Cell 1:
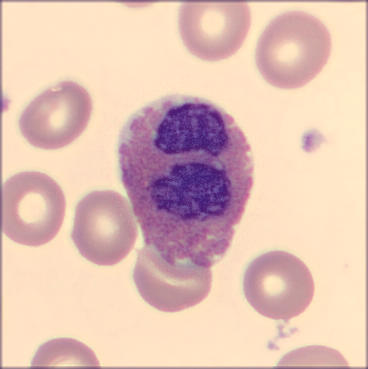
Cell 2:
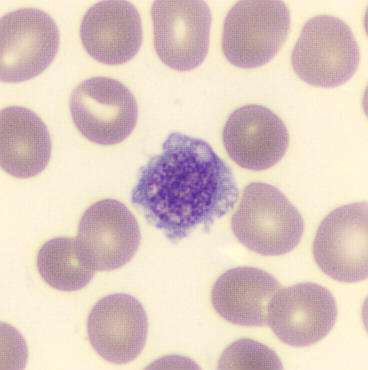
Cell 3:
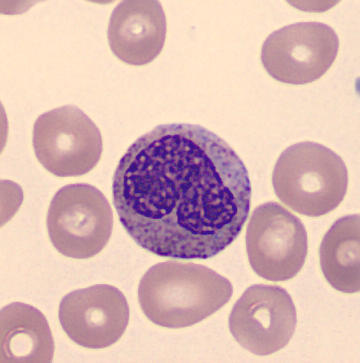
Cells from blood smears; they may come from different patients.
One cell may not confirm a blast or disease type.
Cell 1: eosinophil
Cell 2: giant platelet
Cell 3: metamyelocyte